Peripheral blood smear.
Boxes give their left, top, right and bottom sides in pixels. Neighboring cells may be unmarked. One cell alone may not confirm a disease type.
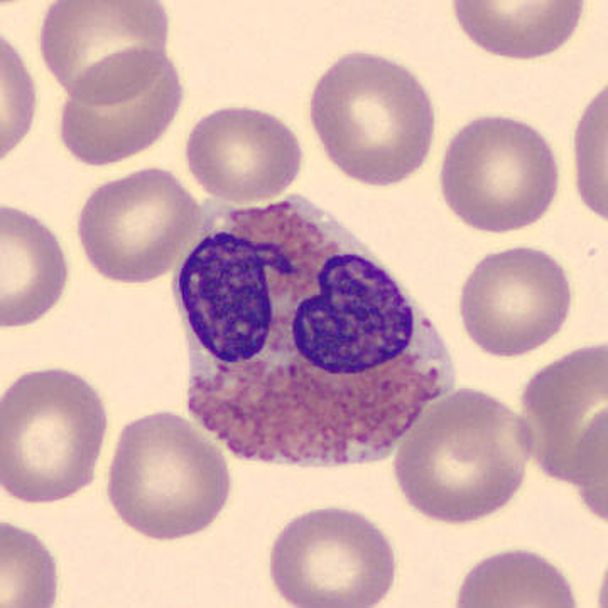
Eosinophil: left=171, top=191, right=453, bottom=471